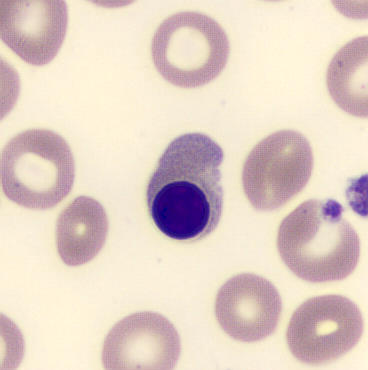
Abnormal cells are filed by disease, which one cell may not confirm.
Peripheral blood smear.
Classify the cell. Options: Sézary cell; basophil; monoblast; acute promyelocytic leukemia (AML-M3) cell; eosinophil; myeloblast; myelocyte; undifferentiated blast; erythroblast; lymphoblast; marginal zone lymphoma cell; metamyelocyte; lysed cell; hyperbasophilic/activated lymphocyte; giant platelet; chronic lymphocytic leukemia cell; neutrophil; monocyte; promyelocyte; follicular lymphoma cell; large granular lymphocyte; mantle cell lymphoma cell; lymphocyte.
Erythroblast.